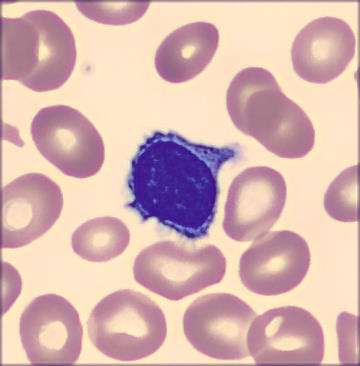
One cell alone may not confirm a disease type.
Blood smear, cell morphology.
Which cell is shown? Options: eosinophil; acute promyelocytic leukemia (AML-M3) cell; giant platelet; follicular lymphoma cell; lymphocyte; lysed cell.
Lymphocyte.